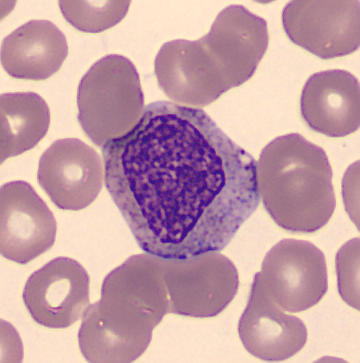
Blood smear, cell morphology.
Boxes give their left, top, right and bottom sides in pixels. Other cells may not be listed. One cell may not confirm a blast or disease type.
left=101, top=99, right=257, bottom=260: myelocyte